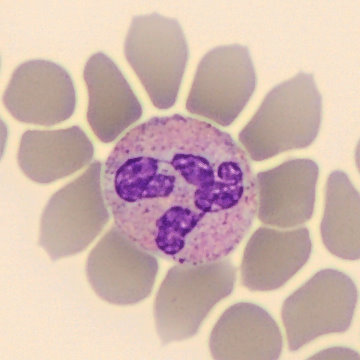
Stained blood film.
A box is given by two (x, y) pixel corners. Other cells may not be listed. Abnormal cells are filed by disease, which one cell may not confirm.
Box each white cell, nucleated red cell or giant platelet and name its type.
Neutrophil: (99, 112)-(258, 267)